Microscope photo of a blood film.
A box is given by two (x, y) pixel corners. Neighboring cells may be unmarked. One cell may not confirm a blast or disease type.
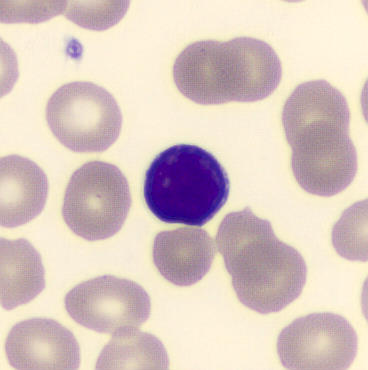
Chronic lymphocytic leukemia cell: (140, 140)-(232, 226)